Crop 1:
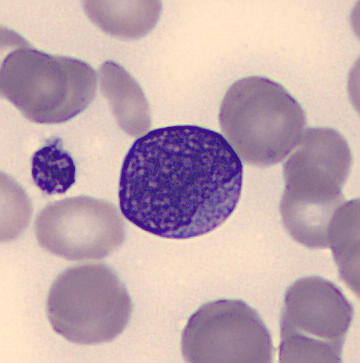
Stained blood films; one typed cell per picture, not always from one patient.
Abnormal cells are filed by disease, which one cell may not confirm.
Monoblast.
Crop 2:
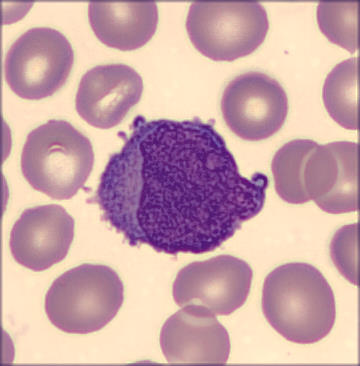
Acute promyelocytic leukemia (AML-M3) cell.
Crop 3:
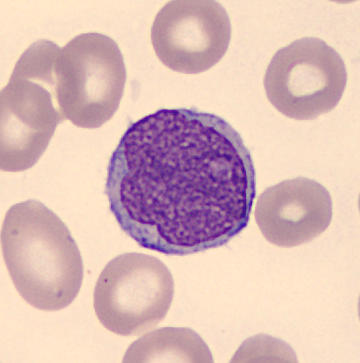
Mantle cell lymphoma cell.
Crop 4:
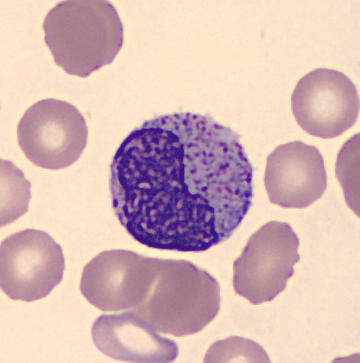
Metamyelocyte.
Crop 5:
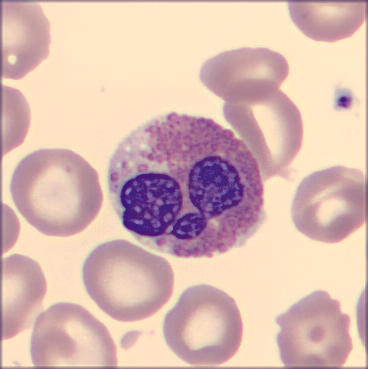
Eosinophil.
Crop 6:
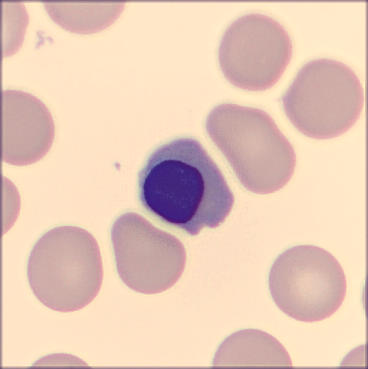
Erythroblast.
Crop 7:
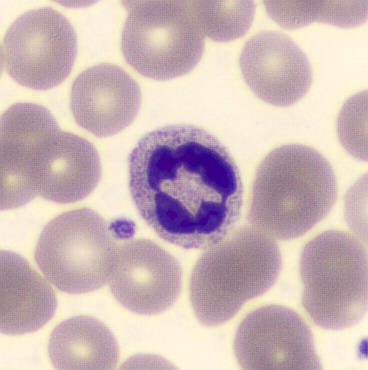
Neutrophil.
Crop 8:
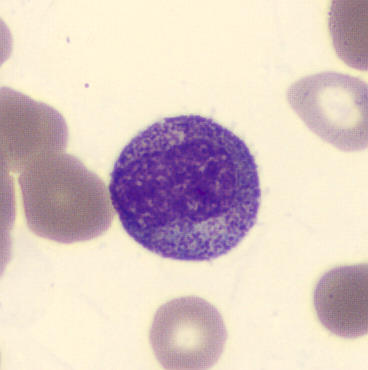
Promyelocyte.